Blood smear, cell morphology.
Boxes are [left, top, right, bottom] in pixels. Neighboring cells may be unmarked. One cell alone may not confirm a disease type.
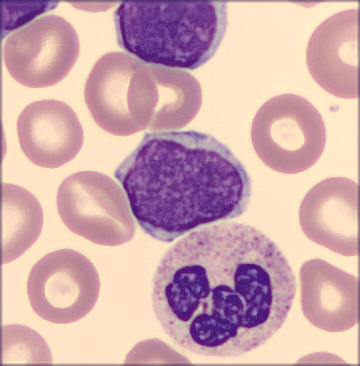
[0, 0, 64, 42]: chronic lymphocytic leukemia cell
[112, 0, 228, 70]: chronic lymphocytic leukemia cell
[116, 128, 252, 244]: chronic lymphocytic leukemia cell
[148, 225, 302, 351]: neutrophil
4 cells are marked: chronic lymphocytic leukemia cell (3) and neutrophil (1).